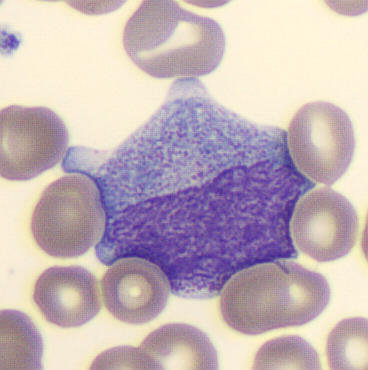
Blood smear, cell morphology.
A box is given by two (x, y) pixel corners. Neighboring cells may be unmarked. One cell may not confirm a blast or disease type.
(88, 77)-(305, 304): promyelocyte